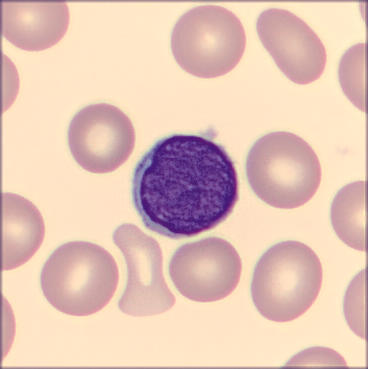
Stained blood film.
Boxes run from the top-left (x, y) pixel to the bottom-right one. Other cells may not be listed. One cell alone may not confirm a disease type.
(130, 131) to (239, 238): Sézary cell